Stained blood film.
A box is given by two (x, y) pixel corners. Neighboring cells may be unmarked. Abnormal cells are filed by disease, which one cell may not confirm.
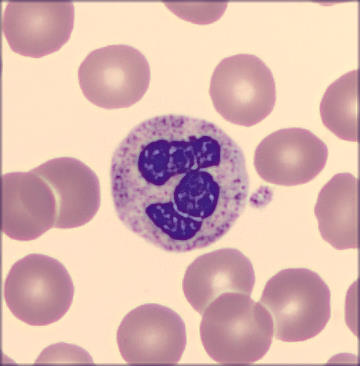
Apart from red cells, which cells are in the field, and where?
Neutrophil: (108, 112)-(247, 256)